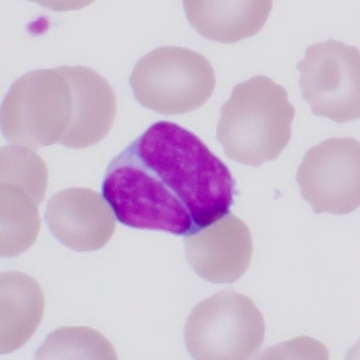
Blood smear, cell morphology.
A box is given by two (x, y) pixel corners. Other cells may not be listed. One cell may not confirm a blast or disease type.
(100, 118)-(237, 237): follicular lymphoma cell